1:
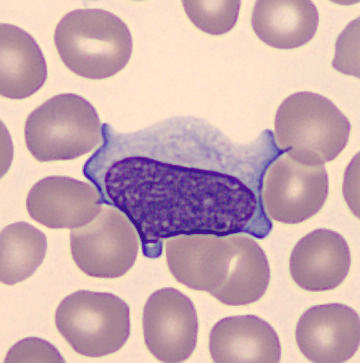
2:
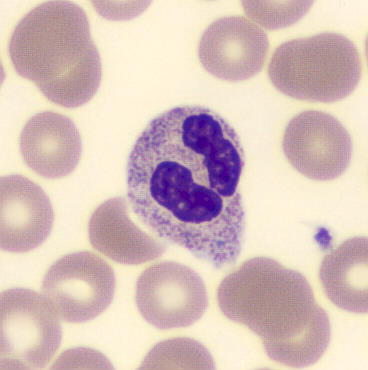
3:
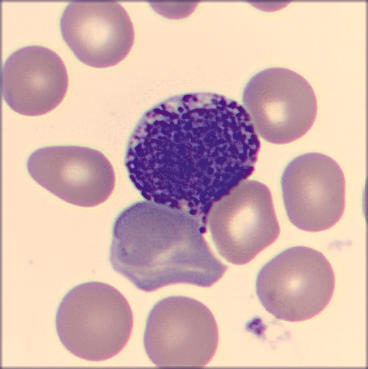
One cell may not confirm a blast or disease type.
Separate pictures from peripheral blood smears.
1: hyperbasophilic/activated lymphocyte
2: neutrophil
3: basophil